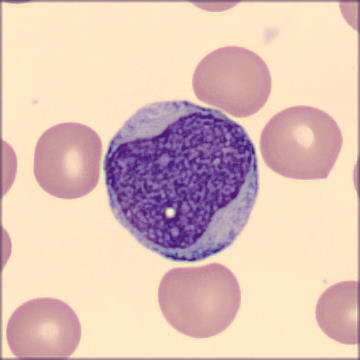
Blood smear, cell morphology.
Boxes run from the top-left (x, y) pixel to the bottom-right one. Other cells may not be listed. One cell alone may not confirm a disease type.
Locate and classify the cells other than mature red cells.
Undifferentiated blast: (102, 98) to (261, 263)